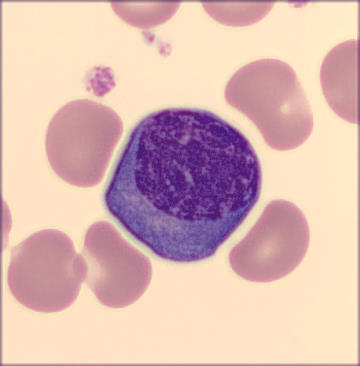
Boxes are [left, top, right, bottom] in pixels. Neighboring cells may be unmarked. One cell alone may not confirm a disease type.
Microscope photo of a blood film.
Hyperbasophilic/activated lymphocyte: [103, 106, 262, 263]